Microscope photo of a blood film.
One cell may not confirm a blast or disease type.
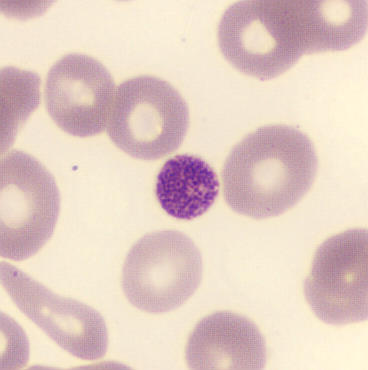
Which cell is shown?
Giant platelet.